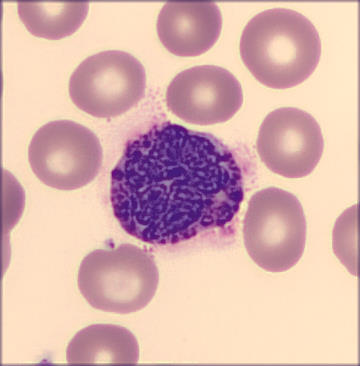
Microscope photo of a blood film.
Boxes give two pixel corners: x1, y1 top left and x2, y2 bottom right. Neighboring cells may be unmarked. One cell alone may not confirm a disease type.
Basophil: x1=105 y1=118 x2=252 y2=256